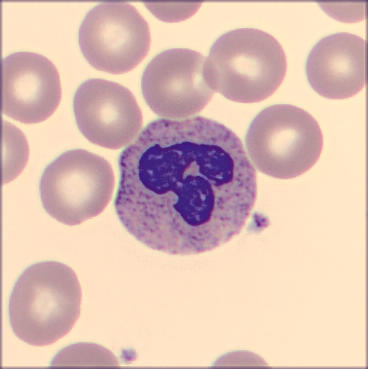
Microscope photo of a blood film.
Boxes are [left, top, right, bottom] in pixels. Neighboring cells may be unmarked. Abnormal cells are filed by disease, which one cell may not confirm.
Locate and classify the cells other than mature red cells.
Neutrophil: [113, 114, 258, 259]